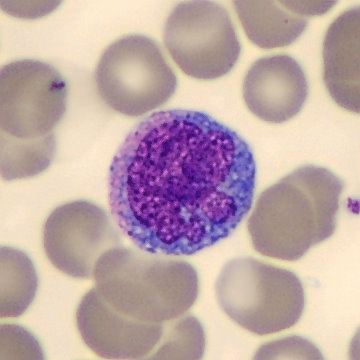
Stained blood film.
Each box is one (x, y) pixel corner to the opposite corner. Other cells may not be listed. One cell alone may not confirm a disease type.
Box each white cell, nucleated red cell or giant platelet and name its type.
Monocyte: (105, 106) to (260, 258)